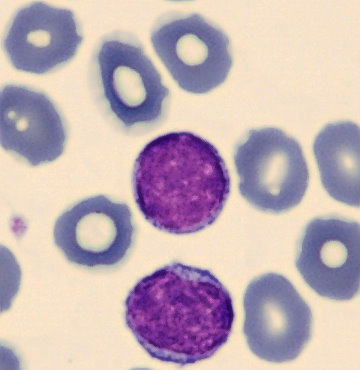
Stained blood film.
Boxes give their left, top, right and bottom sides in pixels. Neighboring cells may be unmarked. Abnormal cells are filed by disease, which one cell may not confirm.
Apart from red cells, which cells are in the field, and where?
Chronic lymphocytic leukemia cell: left=122, top=258, right=237, bottom=367
Chronic lymphocytic leukemia cell: left=129, top=129, right=231, bottom=236